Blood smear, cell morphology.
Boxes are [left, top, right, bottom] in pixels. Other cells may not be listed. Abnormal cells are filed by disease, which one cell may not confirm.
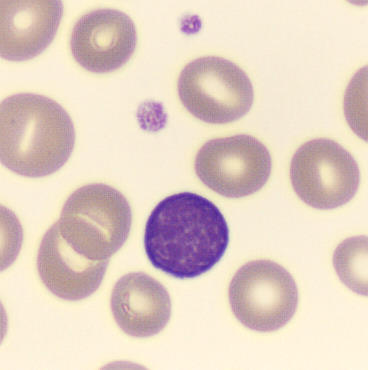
Follicular lymphoma cell: [142, 189, 230, 278]